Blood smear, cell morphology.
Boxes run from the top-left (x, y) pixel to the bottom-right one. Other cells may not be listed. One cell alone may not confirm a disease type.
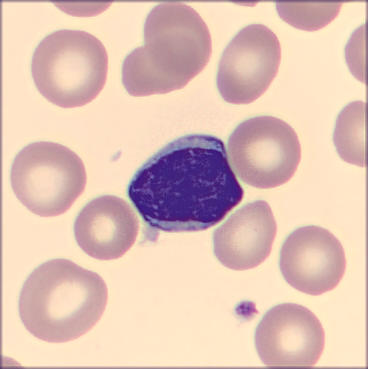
Chronic lymphocytic leukemia cell: (126, 133) to (242, 235)